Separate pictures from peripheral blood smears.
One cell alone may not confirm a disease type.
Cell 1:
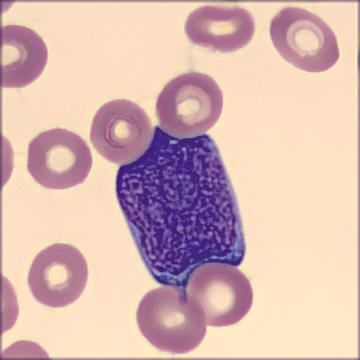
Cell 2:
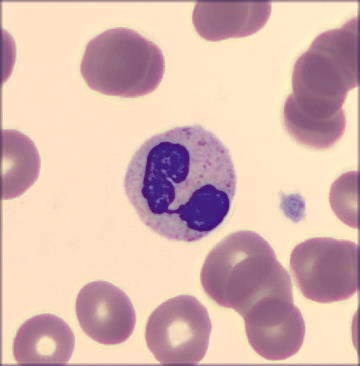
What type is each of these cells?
Cell 1: undifferentiated blast
Cell 2: neutrophil